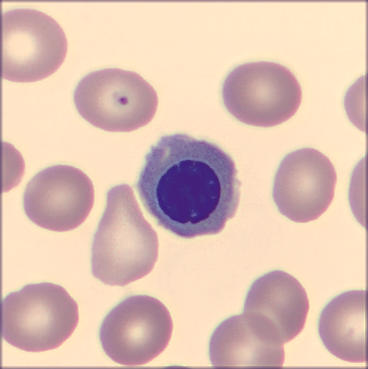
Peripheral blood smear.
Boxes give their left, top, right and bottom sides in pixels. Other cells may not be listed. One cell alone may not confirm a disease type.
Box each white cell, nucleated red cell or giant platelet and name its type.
Erythroblast: left=136, top=132, right=240, bottom=239